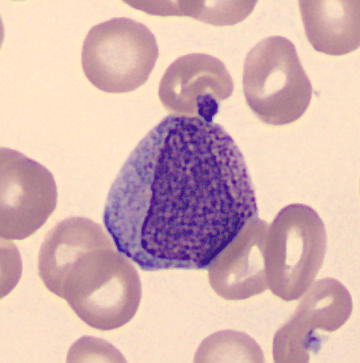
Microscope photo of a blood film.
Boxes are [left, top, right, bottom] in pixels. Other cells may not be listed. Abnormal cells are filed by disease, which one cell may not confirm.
Myelocyte: [101, 114, 258, 273]